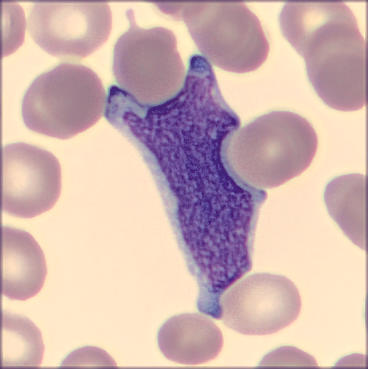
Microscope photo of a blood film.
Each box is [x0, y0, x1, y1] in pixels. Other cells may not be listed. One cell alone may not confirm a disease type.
Myeloblast: [103, 49, 267, 310]